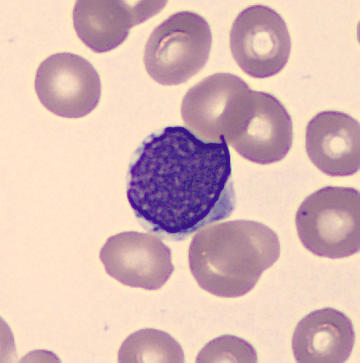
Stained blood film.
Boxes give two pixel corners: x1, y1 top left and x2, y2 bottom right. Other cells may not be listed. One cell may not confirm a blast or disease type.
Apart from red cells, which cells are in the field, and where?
Lymphoblast: x1=124 y1=123 x2=236 y2=240